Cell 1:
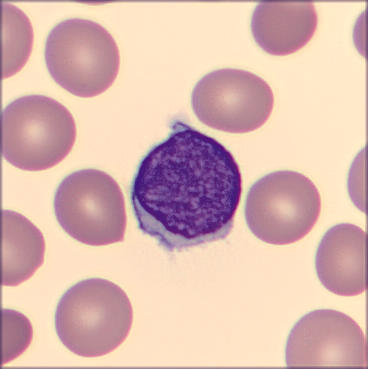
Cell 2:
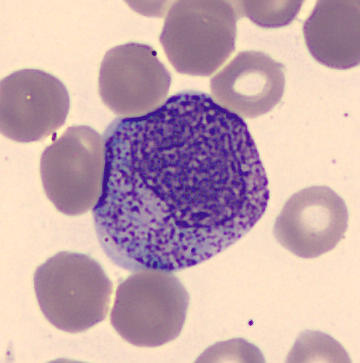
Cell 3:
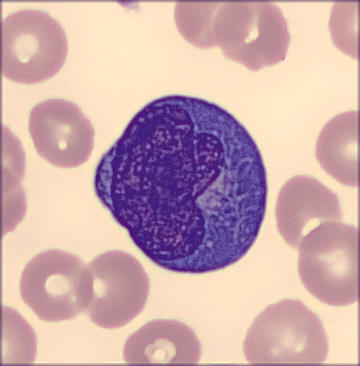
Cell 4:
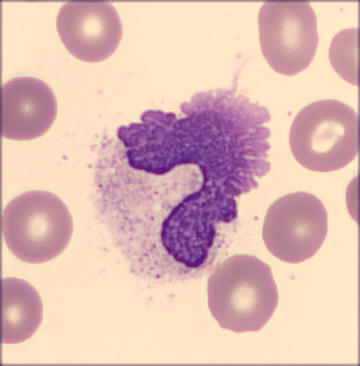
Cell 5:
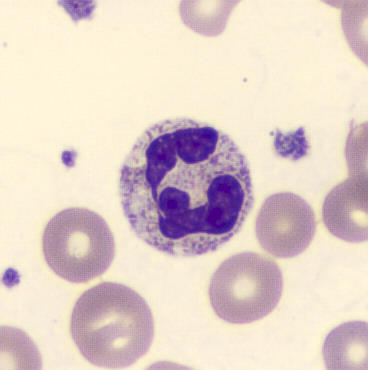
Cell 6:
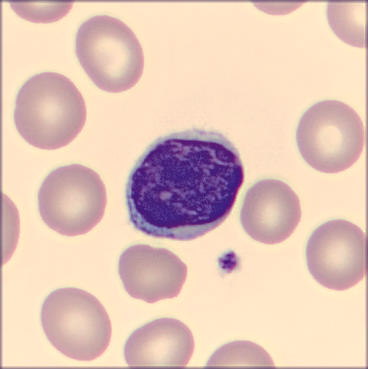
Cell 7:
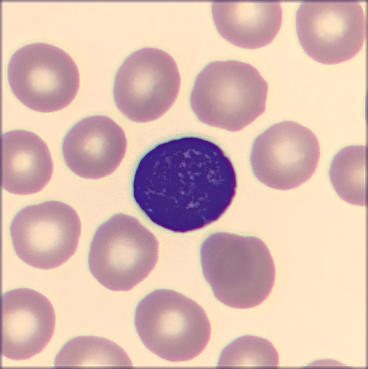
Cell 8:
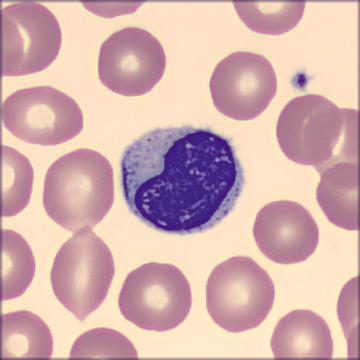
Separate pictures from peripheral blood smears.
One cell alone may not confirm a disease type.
Cell 1: lymphocyte
Cell 2: promyelocyte
Cell 3: hyperbasophilic/activated lymphocyte
Cell 4: lysed cell
Cell 5: neutrophil
Cell 6: chronic lymphocytic leukemia cell
Cell 7: lymphoblast
Cell 8: large granular lymphocyte